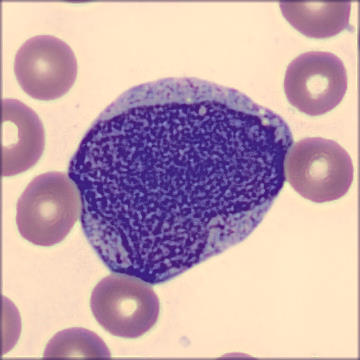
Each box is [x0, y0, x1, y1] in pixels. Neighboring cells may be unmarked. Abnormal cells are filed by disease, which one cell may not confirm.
Blood smear, cell morphology.
Acute promyelocytic leukemia (AML-M3) cell: [72, 72, 290, 285]